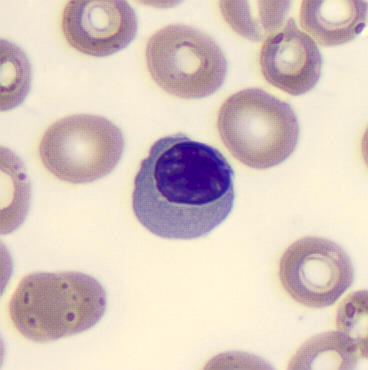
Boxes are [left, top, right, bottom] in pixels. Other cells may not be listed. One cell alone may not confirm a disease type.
Microscope photo of a blood film.
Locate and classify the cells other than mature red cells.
Erythroblast: [130, 131, 238, 241]